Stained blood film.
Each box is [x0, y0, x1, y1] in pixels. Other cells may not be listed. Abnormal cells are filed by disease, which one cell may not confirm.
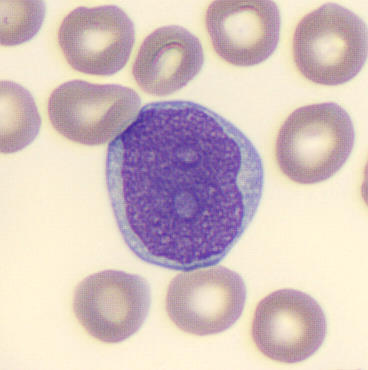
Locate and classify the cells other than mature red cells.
Myeloblast: [100, 98, 267, 273]